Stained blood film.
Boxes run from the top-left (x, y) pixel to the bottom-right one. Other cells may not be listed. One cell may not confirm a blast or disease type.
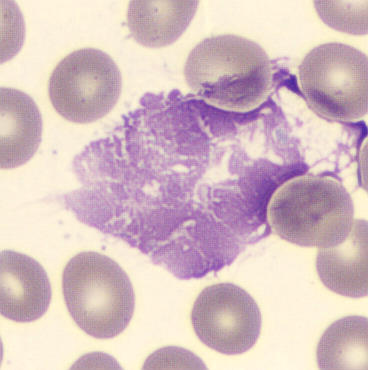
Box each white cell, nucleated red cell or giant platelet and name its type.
Lysed cell: (69, 81) to (309, 281)